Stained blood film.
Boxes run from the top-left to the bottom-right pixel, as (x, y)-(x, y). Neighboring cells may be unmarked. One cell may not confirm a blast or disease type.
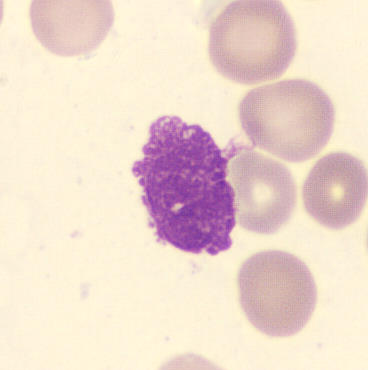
(131, 112)-(240, 258): lysed cell